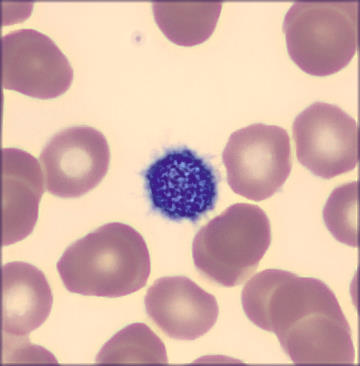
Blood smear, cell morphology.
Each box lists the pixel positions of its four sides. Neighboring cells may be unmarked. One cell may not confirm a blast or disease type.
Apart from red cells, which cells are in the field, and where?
Giant platelet: left=139, top=145, right=221, bottom=223